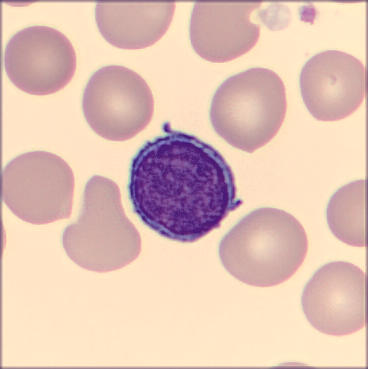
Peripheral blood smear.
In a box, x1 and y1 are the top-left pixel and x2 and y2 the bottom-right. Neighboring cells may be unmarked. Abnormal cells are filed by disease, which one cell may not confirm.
Lymphocyte: x1=126 y1=125 x2=238 y2=243